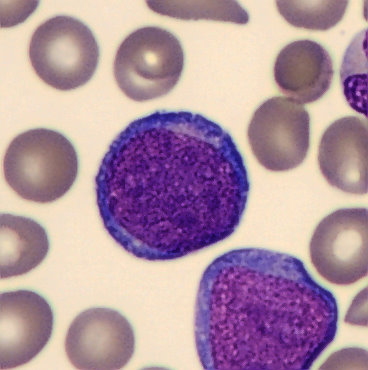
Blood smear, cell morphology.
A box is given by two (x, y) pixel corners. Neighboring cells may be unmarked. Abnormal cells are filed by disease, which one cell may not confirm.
(91, 107)-(254, 262): undifferentiated blast
(189, 245)-(338, 369): undifferentiated blast